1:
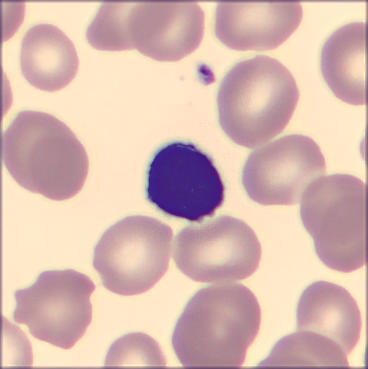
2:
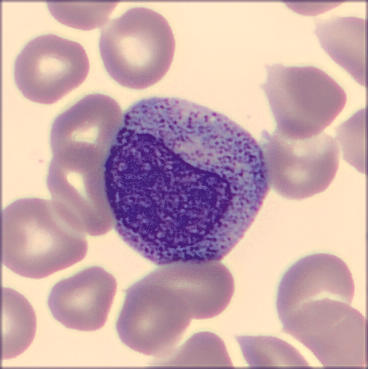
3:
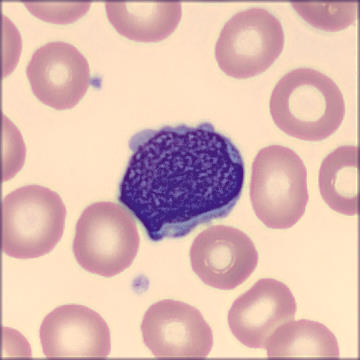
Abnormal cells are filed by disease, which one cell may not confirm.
Separate pictures from peripheral blood smears.
1: lymphocyte
2: myelocyte
3: undifferentiated blast